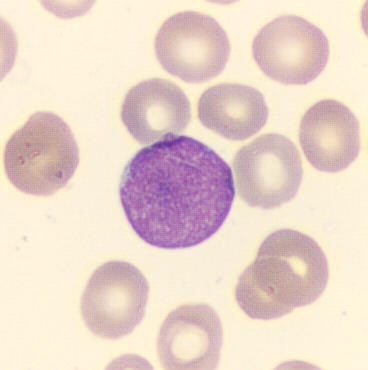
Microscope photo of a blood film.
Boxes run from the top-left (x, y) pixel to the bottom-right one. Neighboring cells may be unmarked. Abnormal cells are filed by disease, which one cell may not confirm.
Lymphoblast: (116, 133) to (236, 252)